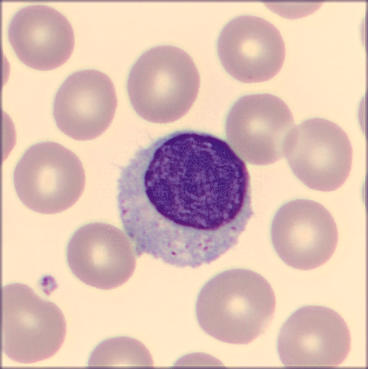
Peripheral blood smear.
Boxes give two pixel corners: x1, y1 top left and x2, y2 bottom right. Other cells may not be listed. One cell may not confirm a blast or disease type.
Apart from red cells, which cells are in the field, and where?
Large granular lymphocyte: x1=115 y1=126 x2=253 y2=270